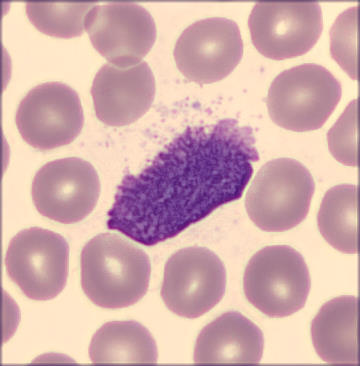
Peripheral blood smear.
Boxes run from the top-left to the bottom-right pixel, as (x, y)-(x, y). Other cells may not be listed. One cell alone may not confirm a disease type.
(106, 120)-(257, 248): lysed cell